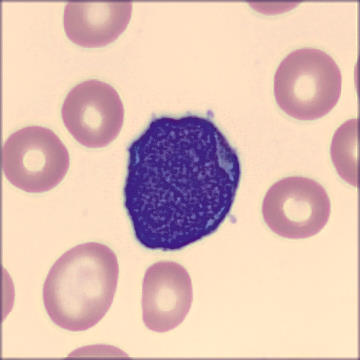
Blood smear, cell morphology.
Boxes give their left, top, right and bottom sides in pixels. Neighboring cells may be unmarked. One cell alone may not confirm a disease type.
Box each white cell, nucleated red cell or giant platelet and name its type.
Acute promyelocytic leukemia (AML-M3) cell: left=122, top=110, right=243, bottom=253